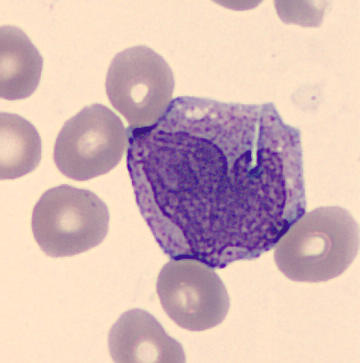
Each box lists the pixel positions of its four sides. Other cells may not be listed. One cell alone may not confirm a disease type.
Blood smear, cell morphology.
Acute promyelocytic leukemia (AML-M3) cell: left=124, top=94, right=305, bottom=272